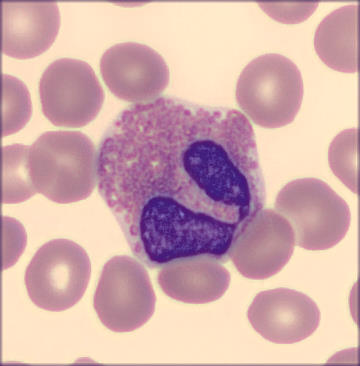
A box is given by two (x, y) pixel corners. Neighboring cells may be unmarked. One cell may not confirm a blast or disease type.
Blood smear, cell morphology.
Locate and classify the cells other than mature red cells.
Eosinophil: (93, 93)-(266, 268)